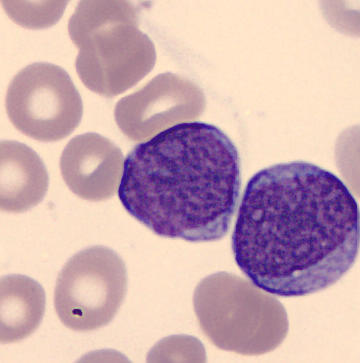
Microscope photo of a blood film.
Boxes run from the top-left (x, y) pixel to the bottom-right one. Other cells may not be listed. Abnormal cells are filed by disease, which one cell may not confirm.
Lymphoblast: (117, 120) to (242, 244)
Lymphoblast: (230, 157) to (357, 298)